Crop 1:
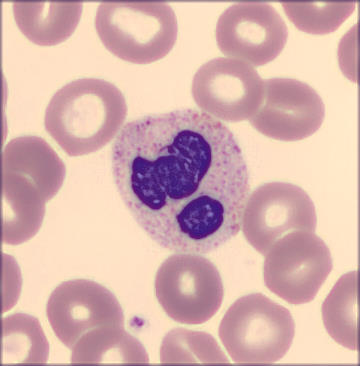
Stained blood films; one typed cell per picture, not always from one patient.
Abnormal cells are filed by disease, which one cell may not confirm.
Neutrophil.
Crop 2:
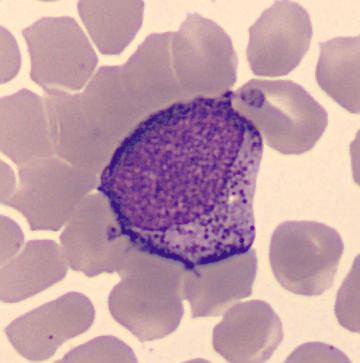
Large granular lymphocyte.